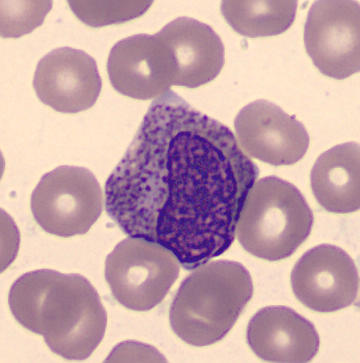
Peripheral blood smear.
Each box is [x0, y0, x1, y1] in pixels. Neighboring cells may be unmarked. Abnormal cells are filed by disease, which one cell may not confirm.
Myelocyte: [101, 89, 257, 270]